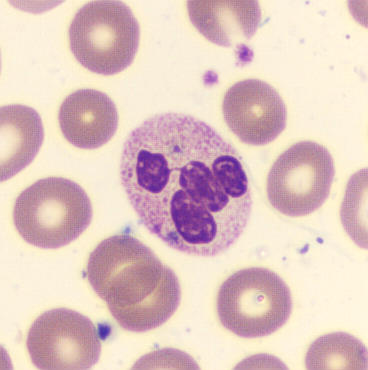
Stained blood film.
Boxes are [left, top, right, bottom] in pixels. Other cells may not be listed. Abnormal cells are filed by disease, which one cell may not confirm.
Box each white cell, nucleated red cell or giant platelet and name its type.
Neutrophil: [117, 109, 255, 259]